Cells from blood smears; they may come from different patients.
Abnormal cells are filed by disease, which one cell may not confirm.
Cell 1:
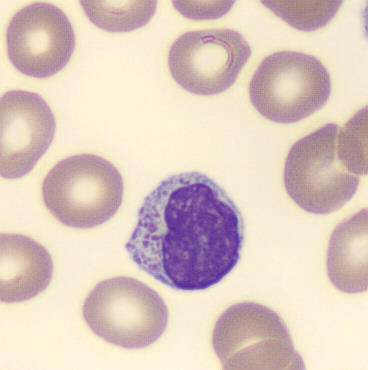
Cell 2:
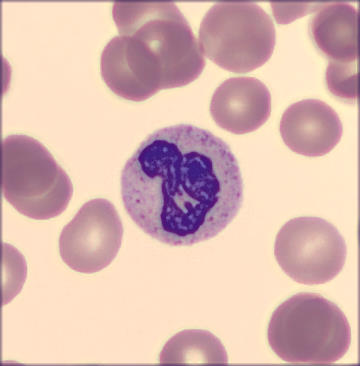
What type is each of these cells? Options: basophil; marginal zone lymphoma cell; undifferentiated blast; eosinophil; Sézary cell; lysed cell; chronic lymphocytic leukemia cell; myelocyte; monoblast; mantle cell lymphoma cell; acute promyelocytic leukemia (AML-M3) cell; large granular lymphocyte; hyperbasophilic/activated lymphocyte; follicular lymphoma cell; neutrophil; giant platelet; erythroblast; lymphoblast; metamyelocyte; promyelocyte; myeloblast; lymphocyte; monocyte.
Cell 1: large granular lymphocyte
Cell 2: neutrophil